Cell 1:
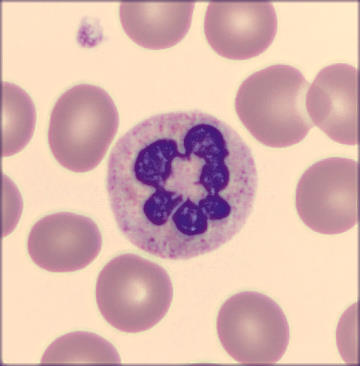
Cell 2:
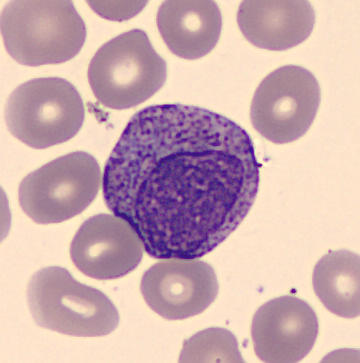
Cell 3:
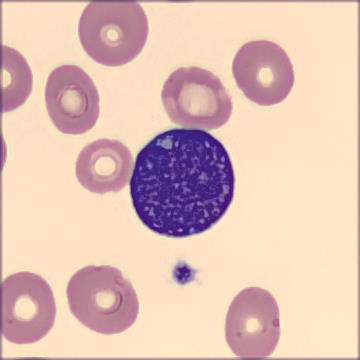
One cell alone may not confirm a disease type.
Separate pictures from peripheral blood smears.
Cell 1: neutrophil
Cell 2: myelocyte
Cell 3: lymphoblast